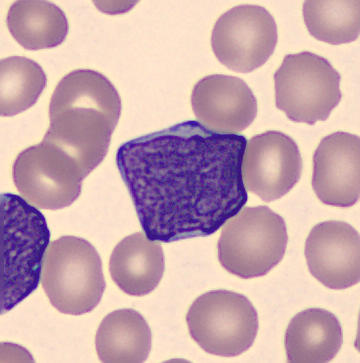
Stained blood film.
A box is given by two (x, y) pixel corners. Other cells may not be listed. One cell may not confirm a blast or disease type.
Lymphoblast: (114, 116)-(250, 244)